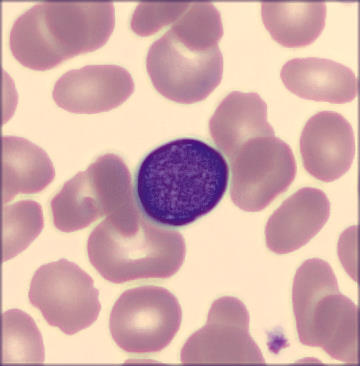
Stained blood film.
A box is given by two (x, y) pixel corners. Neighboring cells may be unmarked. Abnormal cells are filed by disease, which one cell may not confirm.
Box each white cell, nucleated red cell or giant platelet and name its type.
Lymphoblast: (133, 135)-(228, 227)